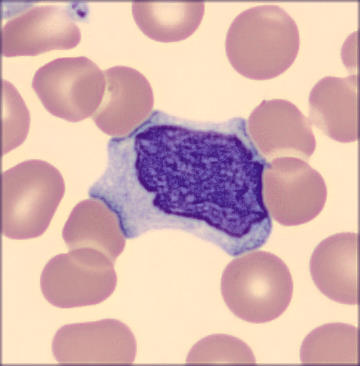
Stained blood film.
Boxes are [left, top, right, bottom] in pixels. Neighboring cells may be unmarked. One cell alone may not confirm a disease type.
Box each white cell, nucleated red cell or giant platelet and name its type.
Marginal zone lymphoma cell: [92, 105, 273, 257]